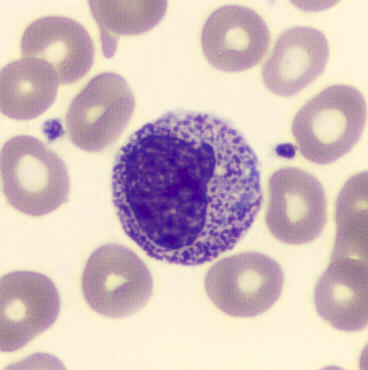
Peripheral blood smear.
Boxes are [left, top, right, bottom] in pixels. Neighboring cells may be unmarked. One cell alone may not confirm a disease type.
[108, 107, 265, 268]: myelocyte